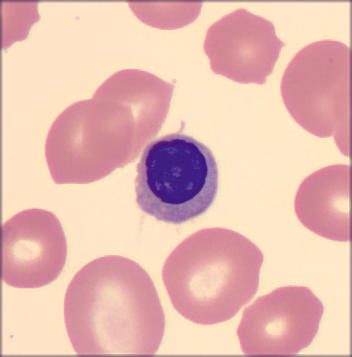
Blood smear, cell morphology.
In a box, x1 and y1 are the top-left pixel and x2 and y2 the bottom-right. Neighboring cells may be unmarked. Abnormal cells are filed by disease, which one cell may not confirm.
Erythroblast: x1=132 y1=133 x2=221 y2=223